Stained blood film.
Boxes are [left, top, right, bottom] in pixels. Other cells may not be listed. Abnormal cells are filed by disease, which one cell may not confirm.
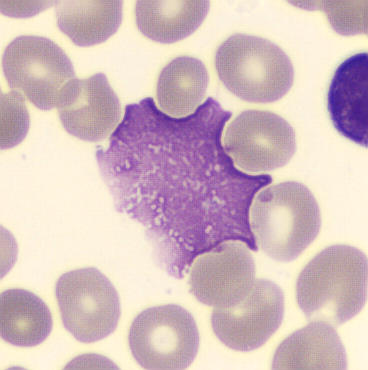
Lysed cell: [95, 95, 266, 280]